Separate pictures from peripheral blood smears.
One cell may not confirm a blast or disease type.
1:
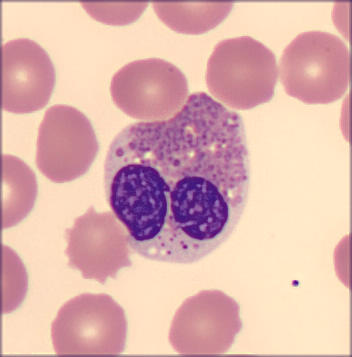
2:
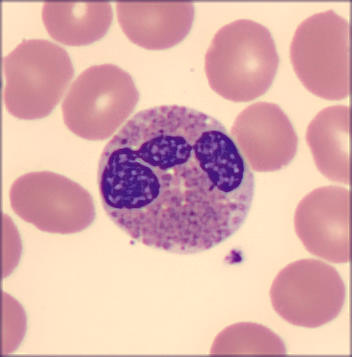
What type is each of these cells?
1: eosinophil
2: eosinophil